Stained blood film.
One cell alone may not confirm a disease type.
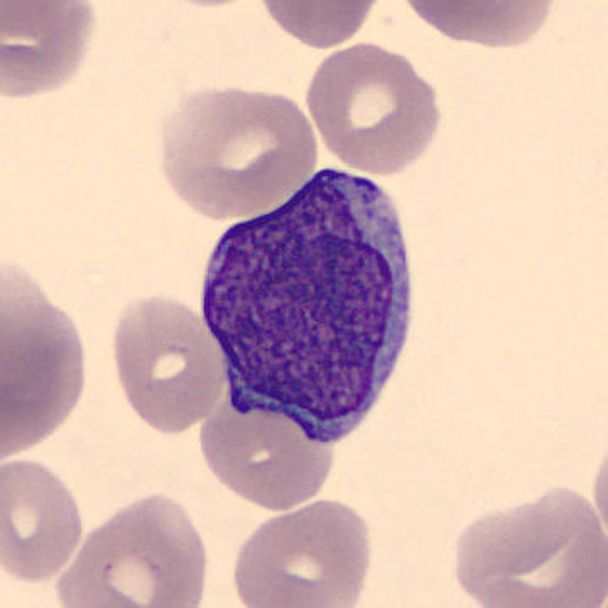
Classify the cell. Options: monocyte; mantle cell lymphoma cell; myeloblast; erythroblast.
Myeloblast.